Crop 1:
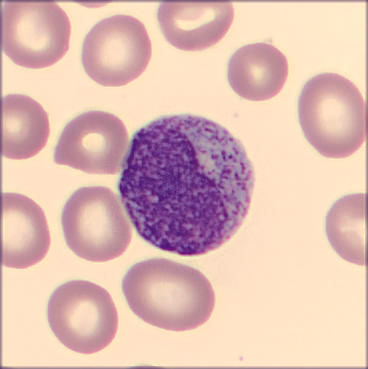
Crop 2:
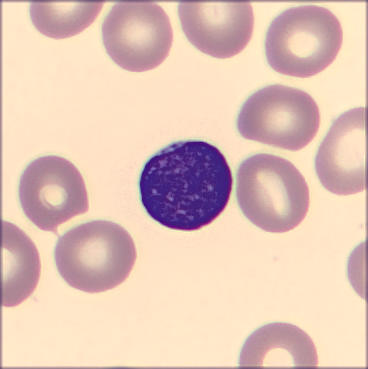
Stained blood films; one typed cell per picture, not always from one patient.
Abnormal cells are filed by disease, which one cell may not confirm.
Crop 1: myelocyte
Crop 2: lymphoblast